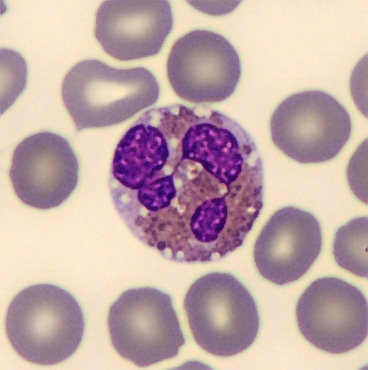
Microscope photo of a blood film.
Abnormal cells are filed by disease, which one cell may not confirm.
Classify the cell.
The cell is an eosinophil.